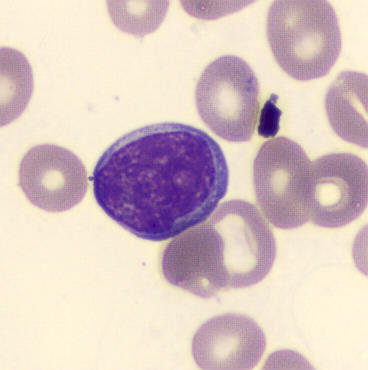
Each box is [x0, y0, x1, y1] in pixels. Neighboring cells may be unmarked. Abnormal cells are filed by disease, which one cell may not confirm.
Peripheral blood smear.
Hyperbasophilic/activated lymphocyte: [89, 119, 229, 242]